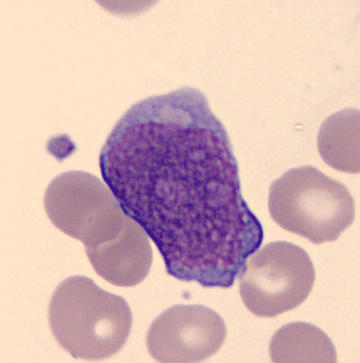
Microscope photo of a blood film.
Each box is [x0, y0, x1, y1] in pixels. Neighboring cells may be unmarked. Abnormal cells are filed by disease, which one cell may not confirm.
[95, 86, 260, 290]: myeloblast